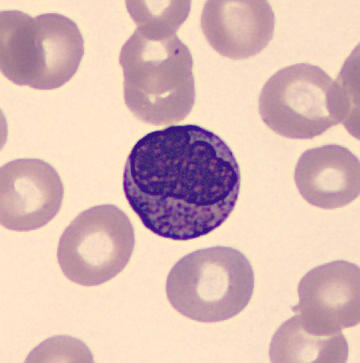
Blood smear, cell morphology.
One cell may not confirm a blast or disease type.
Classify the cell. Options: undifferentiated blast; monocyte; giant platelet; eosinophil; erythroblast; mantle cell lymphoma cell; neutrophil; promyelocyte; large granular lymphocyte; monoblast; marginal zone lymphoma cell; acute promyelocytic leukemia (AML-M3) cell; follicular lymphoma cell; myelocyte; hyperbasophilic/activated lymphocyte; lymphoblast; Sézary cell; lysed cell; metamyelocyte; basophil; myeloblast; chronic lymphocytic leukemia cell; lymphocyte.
This is a metamyelocyte.